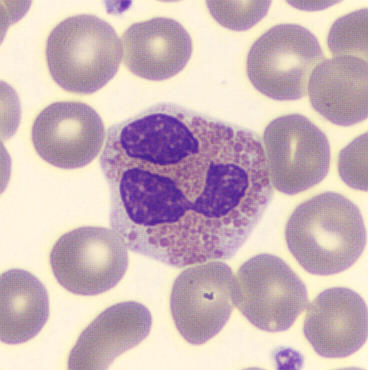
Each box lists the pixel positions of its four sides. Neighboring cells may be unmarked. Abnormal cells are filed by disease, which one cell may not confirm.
Peripheral blood smear.
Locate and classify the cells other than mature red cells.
Eosinophil: left=99, top=98, right=275, bottom=270